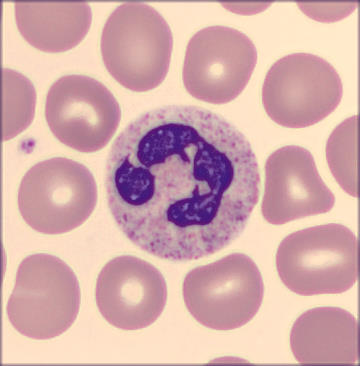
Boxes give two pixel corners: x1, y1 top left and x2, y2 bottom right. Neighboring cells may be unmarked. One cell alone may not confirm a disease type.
Microscope photo of a blood film.
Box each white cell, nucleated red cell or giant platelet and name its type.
Neutrophil: x1=104 y1=104 x2=260 y2=262